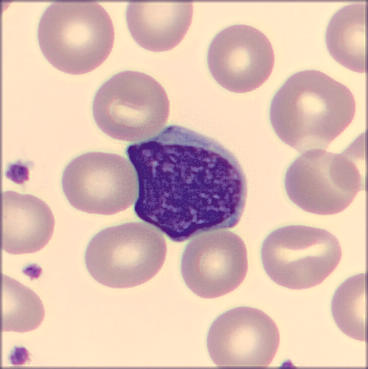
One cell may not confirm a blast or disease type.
Stained blood film.
This is a chronic lymphocytic leukemia cell.